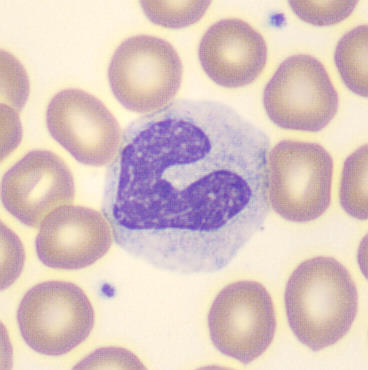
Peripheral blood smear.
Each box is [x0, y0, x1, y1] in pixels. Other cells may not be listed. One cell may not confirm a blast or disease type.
[99, 98, 275, 277]: monocyte